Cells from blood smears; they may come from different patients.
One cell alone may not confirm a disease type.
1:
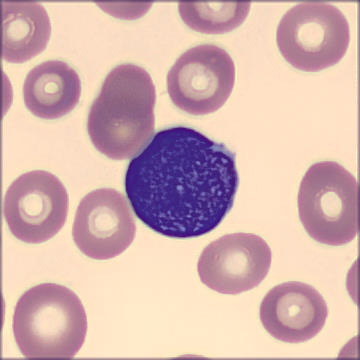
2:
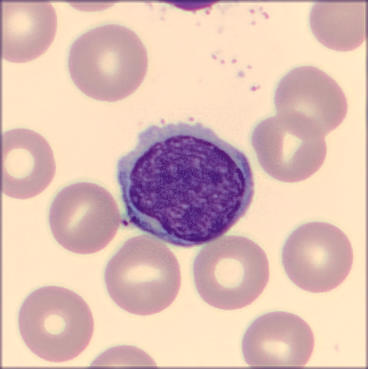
1: undifferentiated blast
2: chronic lymphocytic leukemia cell